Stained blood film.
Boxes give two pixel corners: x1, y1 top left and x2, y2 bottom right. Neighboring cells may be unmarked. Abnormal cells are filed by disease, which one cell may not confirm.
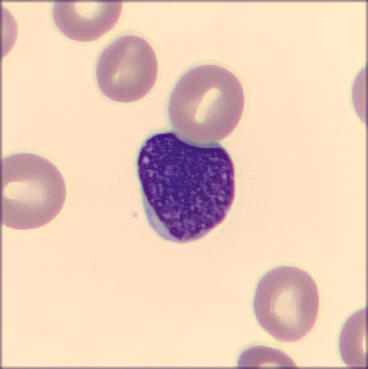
Lymphoblast: x1=134 y1=128 x2=236 y2=243